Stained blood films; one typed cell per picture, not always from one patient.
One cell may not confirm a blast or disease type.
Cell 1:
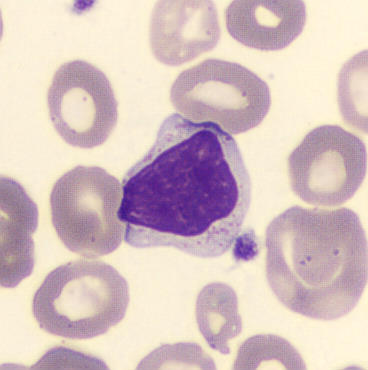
Large granular lymphocyte.
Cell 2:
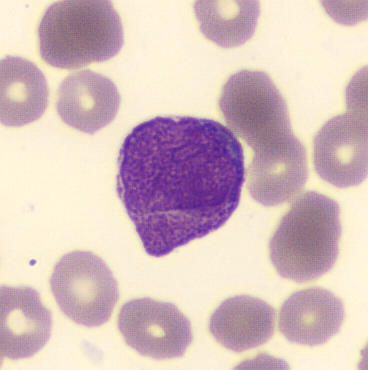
Acute promyelocytic leukemia (AML-M3) cell.
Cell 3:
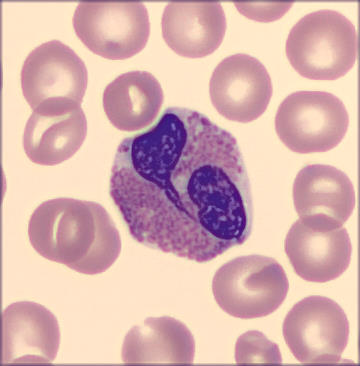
Eosinophil.
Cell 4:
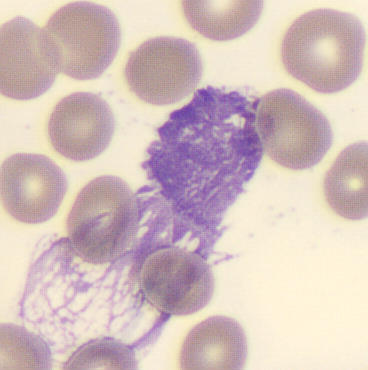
Lysed cell.
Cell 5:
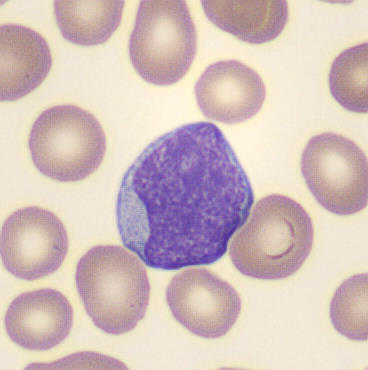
Undifferentiated blast.
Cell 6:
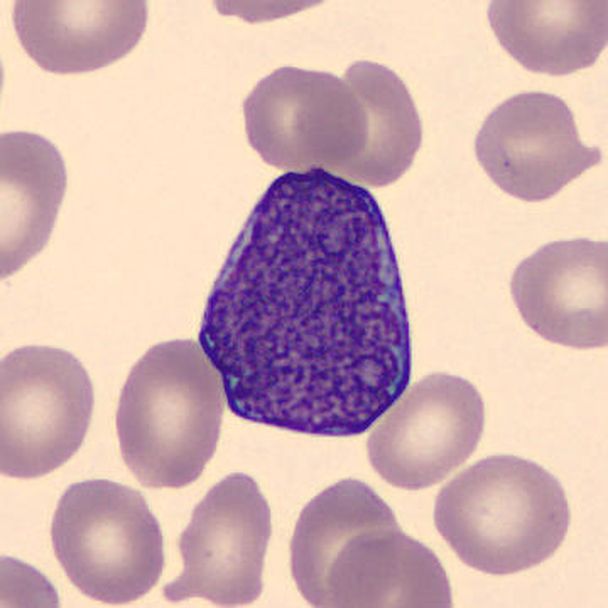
Myeloblast.